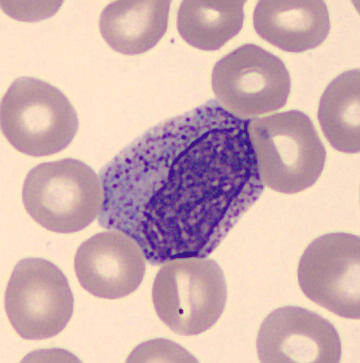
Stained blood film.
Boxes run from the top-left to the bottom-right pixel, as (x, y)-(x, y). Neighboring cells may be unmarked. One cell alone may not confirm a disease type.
(97, 101)-(267, 267): metamyelocyte